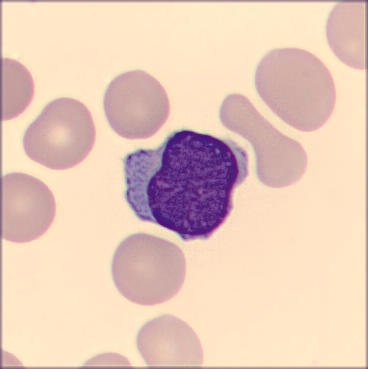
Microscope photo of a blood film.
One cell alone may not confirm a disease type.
This is a lymphocyte.